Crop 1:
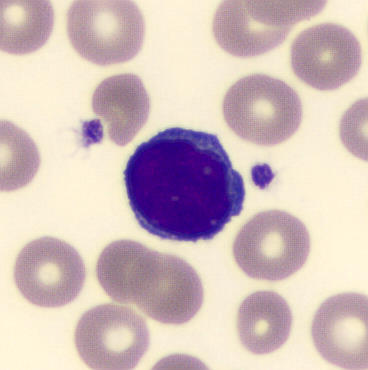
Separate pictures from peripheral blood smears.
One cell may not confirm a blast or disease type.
Lymphocyte.
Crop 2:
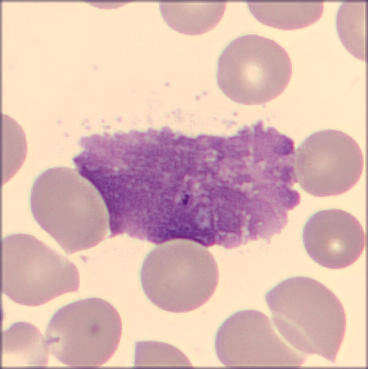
Lysed cell.
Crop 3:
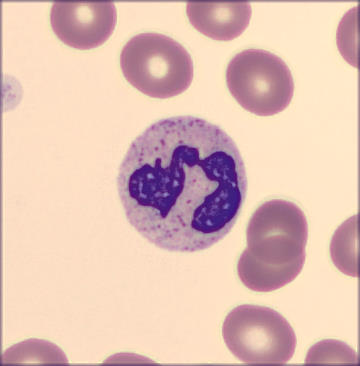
Neutrophil.
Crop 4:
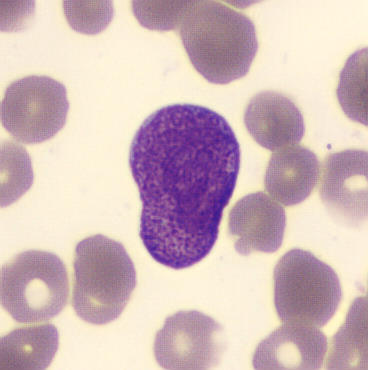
Acute promyelocytic leukemia (AML-M3) cell.
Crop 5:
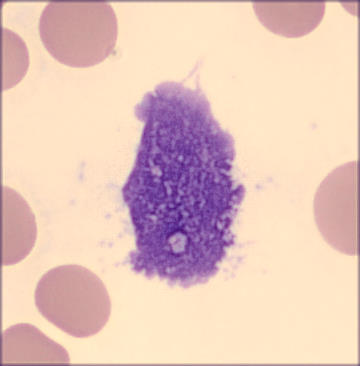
Lysed cell.
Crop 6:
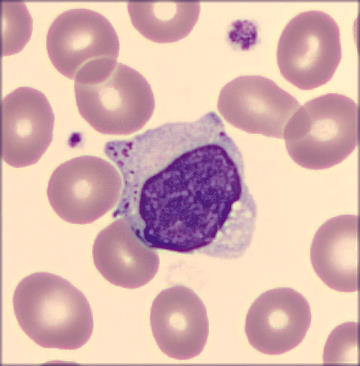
Large granular lymphocyte.